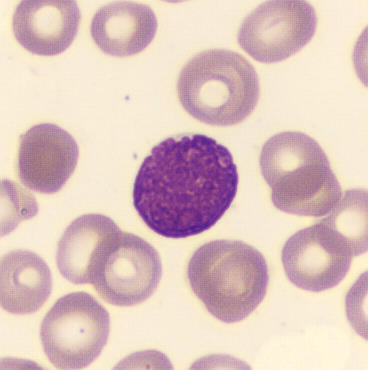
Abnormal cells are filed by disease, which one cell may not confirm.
Stained blood film.
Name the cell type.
The cell is a lymphoblast.